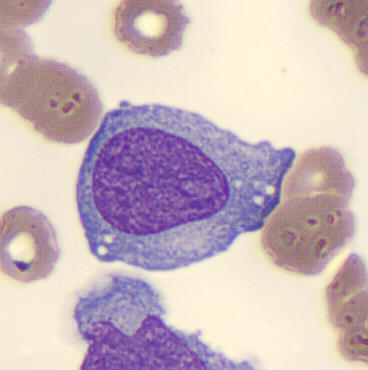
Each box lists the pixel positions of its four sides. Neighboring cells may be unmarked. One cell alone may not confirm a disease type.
Microscope photo of a blood film.
left=69, top=96, right=294, bottom=277: monoblast
left=71, top=277, right=264, bottom=370: monoblast